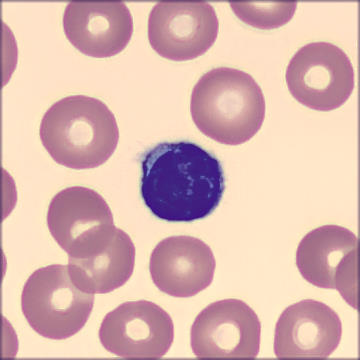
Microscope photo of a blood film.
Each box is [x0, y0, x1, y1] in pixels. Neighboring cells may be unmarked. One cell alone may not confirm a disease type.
[137, 137, 227, 222]: chronic lymphocytic leukemia cell